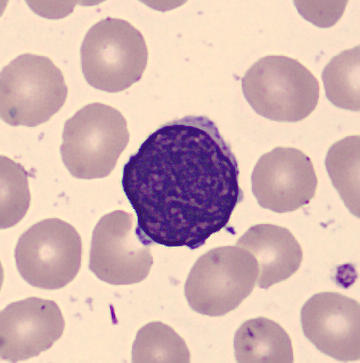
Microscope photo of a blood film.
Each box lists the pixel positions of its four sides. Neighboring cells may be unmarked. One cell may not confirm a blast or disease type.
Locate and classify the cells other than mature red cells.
Sézary cell: left=120, top=115, right=242, bottom=250